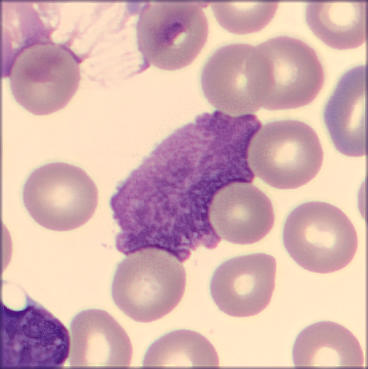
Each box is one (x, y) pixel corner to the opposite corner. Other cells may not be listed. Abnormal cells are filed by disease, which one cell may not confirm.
Blood smear, cell morphology.
Lysed cell: (110, 109) to (264, 265)